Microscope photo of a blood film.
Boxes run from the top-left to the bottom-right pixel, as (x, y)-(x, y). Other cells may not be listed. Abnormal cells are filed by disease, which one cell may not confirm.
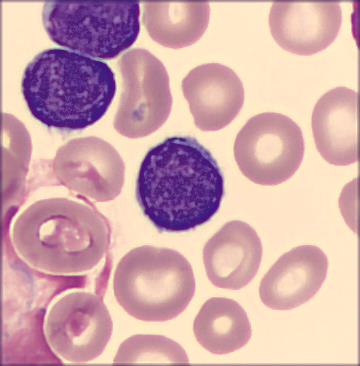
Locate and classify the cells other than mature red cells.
Chronic lymphocytic leukemia cell: (19, 45)-(116, 130)
Chronic lymphocytic leukemia cell: (41, 0)-(141, 61)
Chronic lymphocytic leukemia cell: (133, 134)-(226, 233)
3 cells are marked: chronic lymphocytic leukemia cell (3).